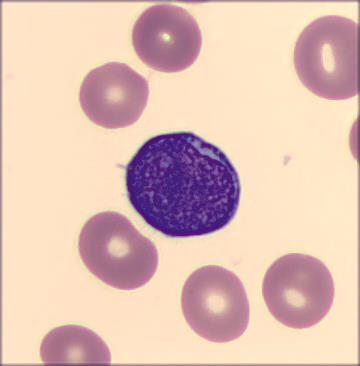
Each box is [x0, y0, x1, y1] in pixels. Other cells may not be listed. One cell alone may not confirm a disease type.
Blood smear, cell morphology.
Lymphoblast: [124, 128, 241, 239]